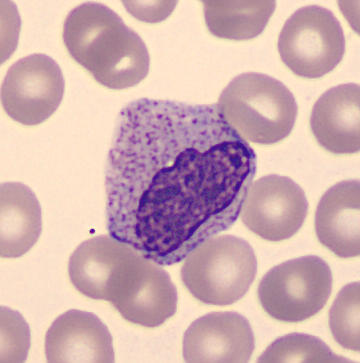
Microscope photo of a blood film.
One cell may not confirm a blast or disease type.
Cell type: metamyelocyte.